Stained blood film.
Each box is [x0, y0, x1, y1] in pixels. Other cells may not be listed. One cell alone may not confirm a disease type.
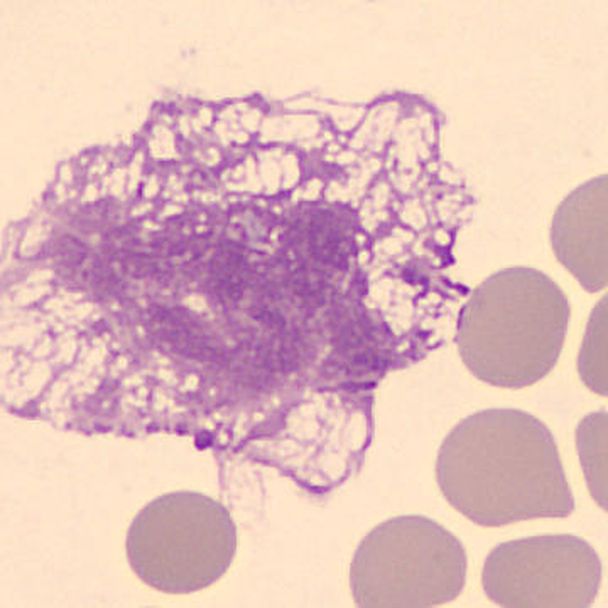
[11, 79, 475, 483]: lysed cell